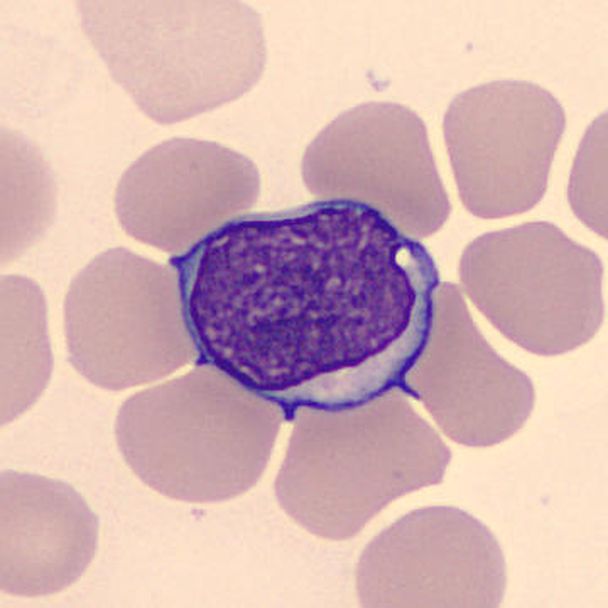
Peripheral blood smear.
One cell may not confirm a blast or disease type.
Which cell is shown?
Myeloblast.